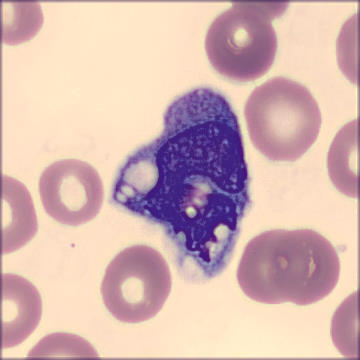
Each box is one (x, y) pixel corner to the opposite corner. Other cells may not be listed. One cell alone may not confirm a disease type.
Stained blood film.
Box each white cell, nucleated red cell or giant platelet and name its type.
Monocyte: (112, 84) to (253, 285)